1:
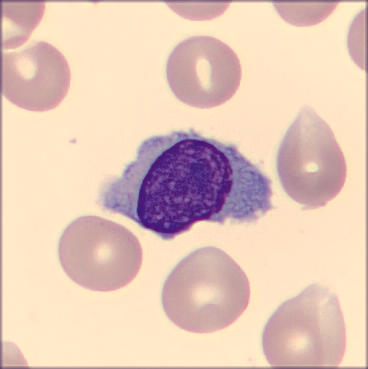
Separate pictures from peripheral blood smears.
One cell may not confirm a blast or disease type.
Marginal zone lymphoma cell.
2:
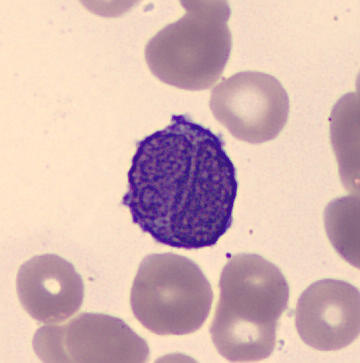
Acute promyelocytic leukemia (AML-M3) cell.
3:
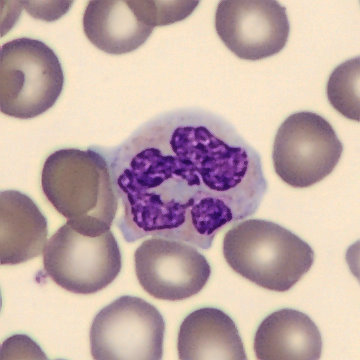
Neutrophil.